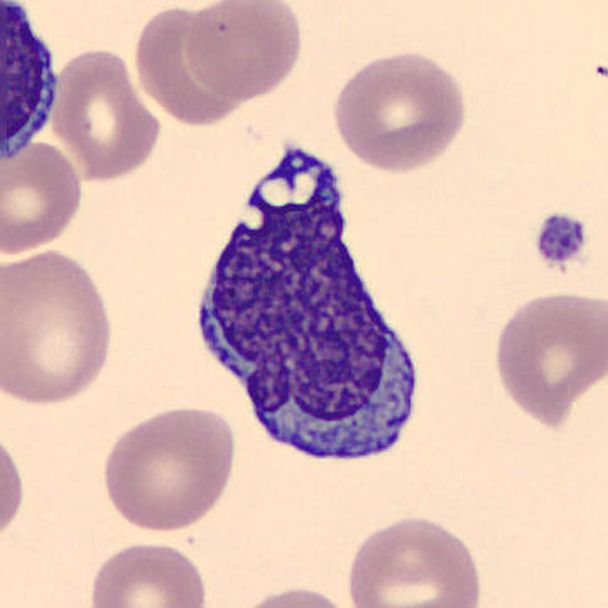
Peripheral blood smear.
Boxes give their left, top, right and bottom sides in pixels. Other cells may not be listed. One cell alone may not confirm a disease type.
left=195, top=146, right=420, bottom=467: monoblast